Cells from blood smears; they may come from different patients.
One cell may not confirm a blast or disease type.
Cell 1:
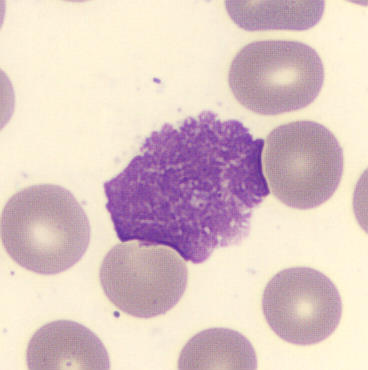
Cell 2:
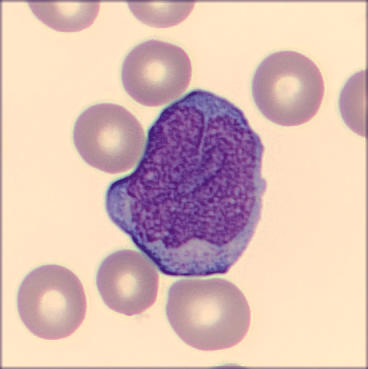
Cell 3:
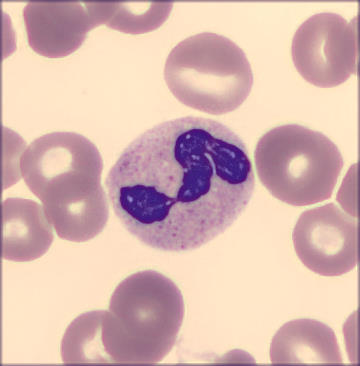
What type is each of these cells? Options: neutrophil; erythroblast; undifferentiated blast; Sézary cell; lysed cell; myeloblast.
Cell 1: lysed cell
Cell 2: myeloblast
Cell 3: neutrophil